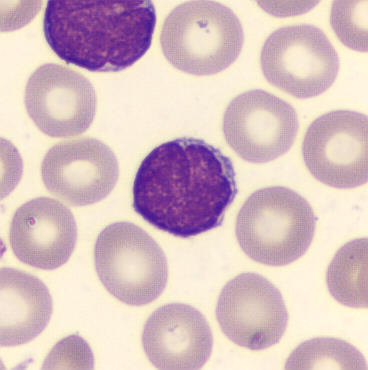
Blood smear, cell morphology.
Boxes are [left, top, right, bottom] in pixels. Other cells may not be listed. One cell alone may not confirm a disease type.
Marginal zone lymphoma cell: [30, 0, 149, 78]
Mantle cell lymphoma cell: [130, 135, 240, 239]